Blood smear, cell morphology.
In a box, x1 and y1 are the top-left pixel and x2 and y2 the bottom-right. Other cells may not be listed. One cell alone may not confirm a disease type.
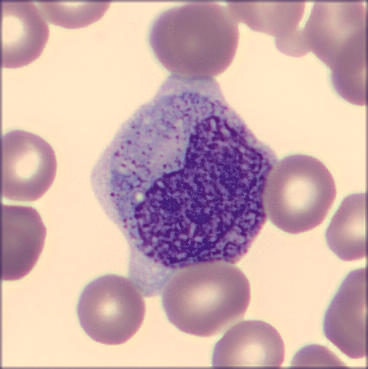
x1=90 y1=67 x2=275 y2=297: monocyte